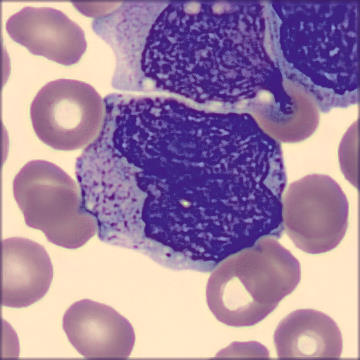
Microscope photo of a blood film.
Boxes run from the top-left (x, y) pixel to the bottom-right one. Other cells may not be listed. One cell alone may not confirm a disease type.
(79, 85) to (291, 327): acute promyelocytic leukemia (AML-M3) cell
(81, 0) to (275, 88): acute promyelocytic leukemia (AML-M3) cell